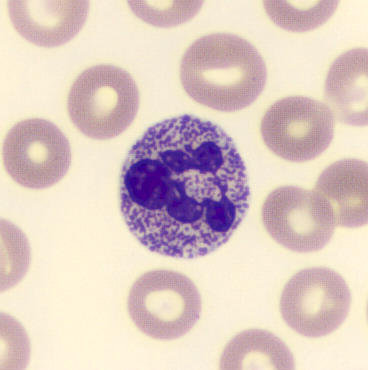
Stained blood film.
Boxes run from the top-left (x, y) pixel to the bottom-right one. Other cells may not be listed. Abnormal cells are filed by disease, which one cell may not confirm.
Neutrophil: (115, 111) to (255, 262)